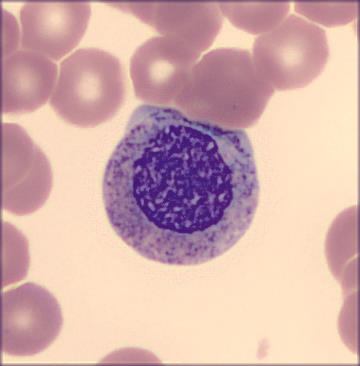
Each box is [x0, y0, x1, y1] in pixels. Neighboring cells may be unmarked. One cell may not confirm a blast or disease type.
Stained blood film.
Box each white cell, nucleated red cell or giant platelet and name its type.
Myelocyte: [100, 104, 260, 266]